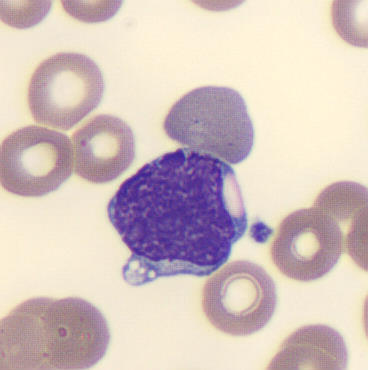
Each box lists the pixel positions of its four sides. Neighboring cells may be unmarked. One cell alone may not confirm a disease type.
Peripheral blood smear.
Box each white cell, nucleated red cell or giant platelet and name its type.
Lymphoblast: left=104, top=144, right=247, bottom=281